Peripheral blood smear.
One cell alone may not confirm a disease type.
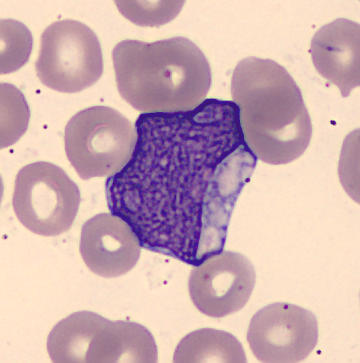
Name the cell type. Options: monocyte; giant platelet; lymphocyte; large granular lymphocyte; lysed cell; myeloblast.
Myeloblast.